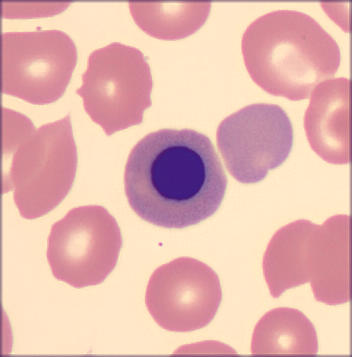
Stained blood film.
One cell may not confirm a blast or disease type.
Erythroblast.